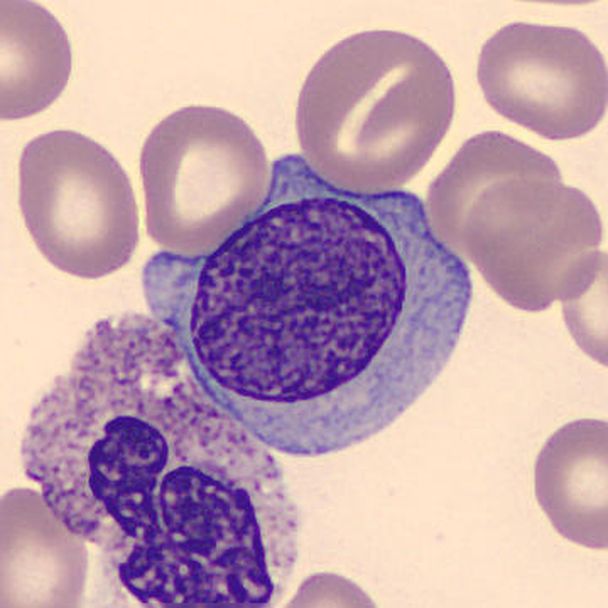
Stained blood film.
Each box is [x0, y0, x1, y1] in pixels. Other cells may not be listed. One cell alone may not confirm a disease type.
[8, 354, 300, 608]: neutrophil
[139, 154, 473, 460]: monoblast